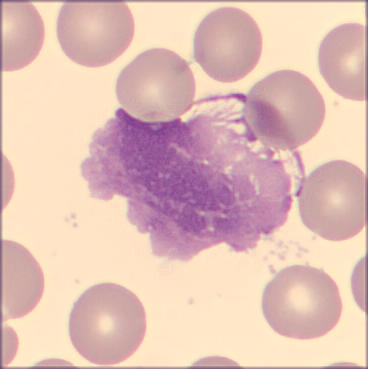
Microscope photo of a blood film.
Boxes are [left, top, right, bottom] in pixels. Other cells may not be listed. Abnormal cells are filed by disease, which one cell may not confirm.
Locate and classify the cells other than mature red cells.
Lysed cell: [86, 95, 304, 259]